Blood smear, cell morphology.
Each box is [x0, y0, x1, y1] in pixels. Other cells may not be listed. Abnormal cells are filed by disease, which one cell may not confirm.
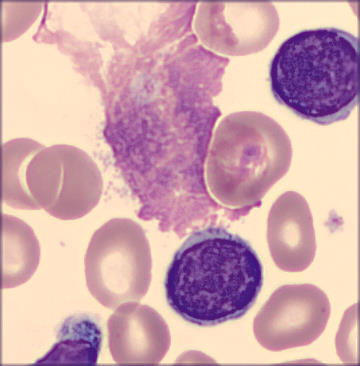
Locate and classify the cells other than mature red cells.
3 cells are marked: chronic lymphocytic leukemia cell (2) and lysed cell (1).
Lysed cell: [61, 8, 210, 216]
Chronic lymphocytic leukemia cell: [162, 225, 262, 328]
Chronic lymphocytic leukemia cell: [268, 26, 358, 127]